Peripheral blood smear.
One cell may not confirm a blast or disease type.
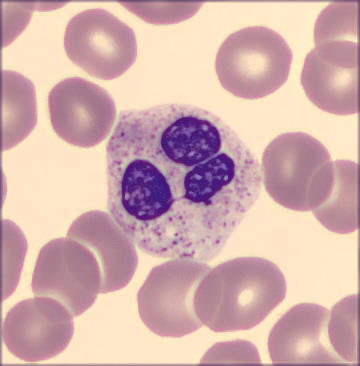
This is a neutrophil.